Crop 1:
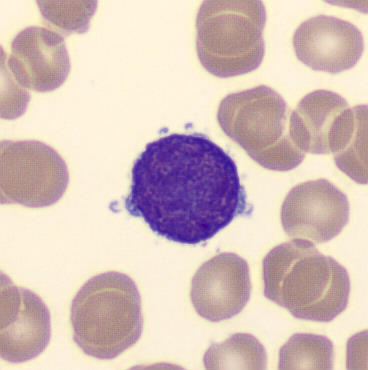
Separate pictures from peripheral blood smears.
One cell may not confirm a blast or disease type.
Myeloblast.
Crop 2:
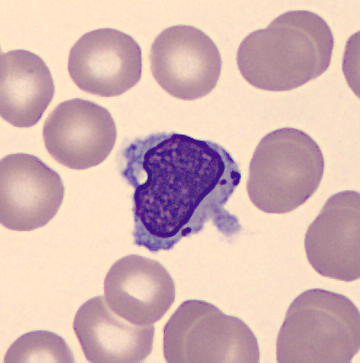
Large granular lymphocyte.
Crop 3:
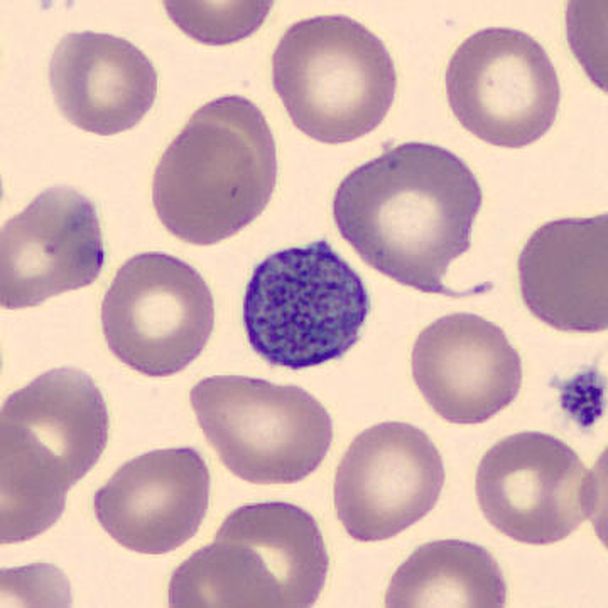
Giant platelet.